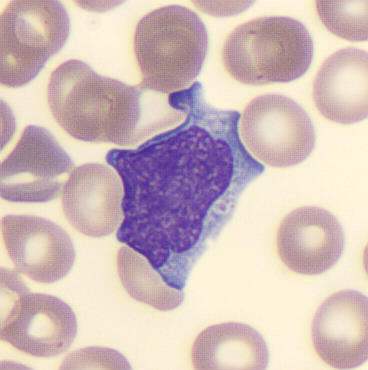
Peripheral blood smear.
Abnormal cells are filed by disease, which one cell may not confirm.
Cell type: hyperbasophilic/activated lymphocyte.